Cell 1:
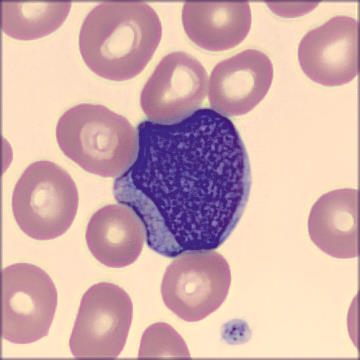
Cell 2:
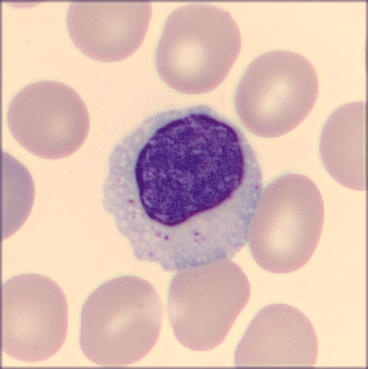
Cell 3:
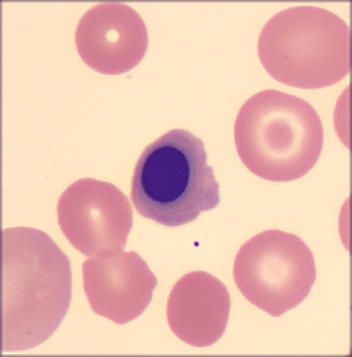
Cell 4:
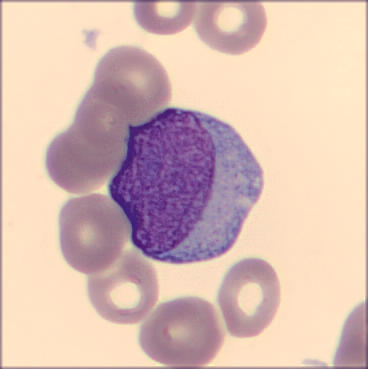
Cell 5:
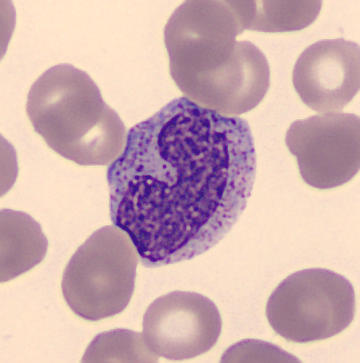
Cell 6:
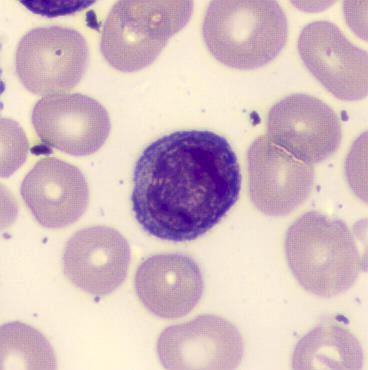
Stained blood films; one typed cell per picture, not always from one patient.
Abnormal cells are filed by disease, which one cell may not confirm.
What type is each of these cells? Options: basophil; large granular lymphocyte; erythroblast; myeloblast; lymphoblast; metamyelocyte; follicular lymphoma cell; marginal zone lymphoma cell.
Cell 1: myeloblast
Cell 2: large granular lymphocyte
Cell 3: erythroblast
Cell 4: myeloblast
Cell 5: metamyelocyte
Cell 6: lymphoblast